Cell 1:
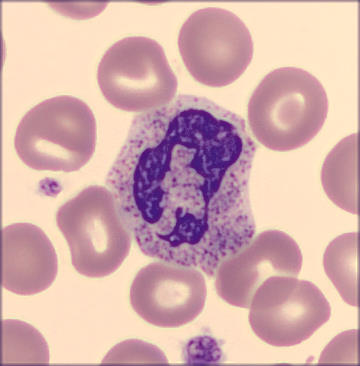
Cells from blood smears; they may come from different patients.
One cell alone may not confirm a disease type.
Neutrophil.
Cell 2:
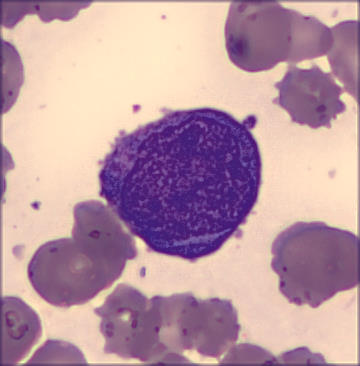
Acute promyelocytic leukemia (AML-M3) cell.